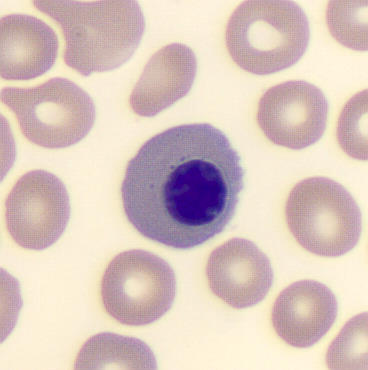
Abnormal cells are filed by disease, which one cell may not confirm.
Blood smear, cell morphology.
Cell type: erythroblast.